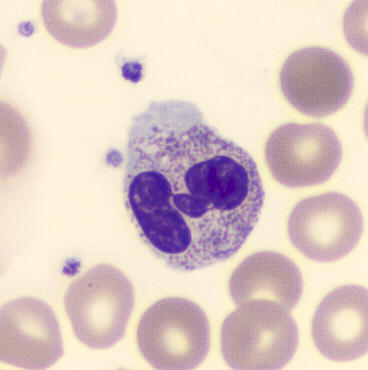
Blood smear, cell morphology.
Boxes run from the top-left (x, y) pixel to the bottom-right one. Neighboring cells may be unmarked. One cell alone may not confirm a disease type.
Neutrophil: (122, 100) to (266, 274)